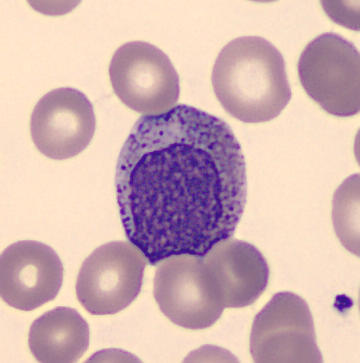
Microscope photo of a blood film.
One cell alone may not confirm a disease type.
Myelocyte.